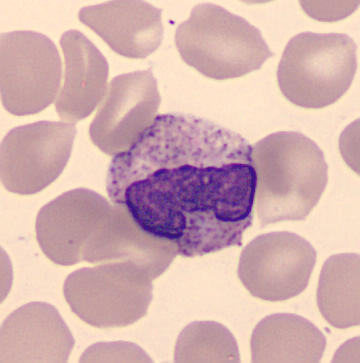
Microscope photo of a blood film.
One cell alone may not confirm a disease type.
Metamyelocyte.